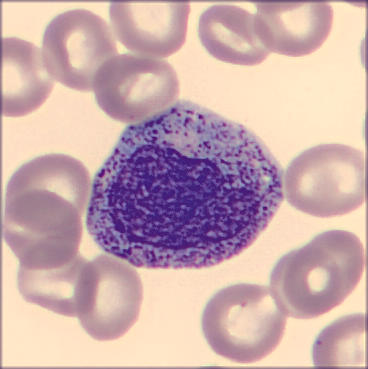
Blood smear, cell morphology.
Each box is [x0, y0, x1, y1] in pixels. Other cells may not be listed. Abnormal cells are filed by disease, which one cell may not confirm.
[83, 98, 285, 273]: myelocyte